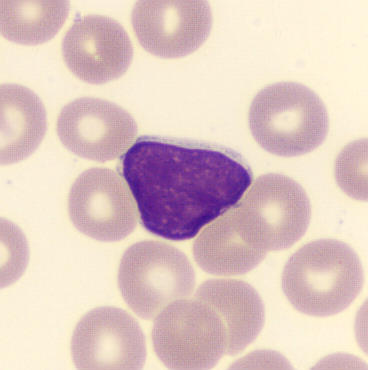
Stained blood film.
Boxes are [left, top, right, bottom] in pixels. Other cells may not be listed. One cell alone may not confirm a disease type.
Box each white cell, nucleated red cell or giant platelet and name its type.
Follicular lymphoma cell: [121, 133, 252, 241]